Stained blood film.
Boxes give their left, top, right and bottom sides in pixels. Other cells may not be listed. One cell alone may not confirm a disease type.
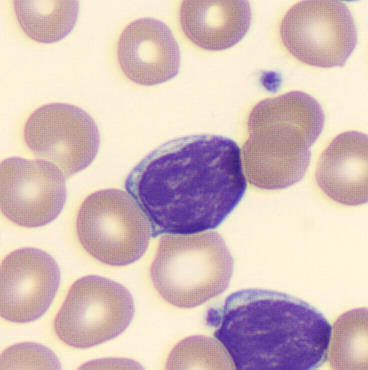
left=124, top=131, right=248, bottom=236: chronic lymphocytic leukemia cell
left=211, top=283, right=335, bottom=369: chronic lymphocytic leukemia cell